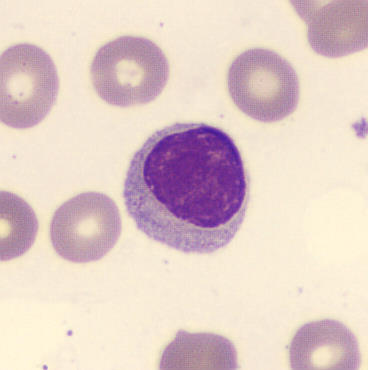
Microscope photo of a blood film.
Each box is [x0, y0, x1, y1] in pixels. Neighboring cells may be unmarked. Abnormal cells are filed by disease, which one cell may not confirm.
Lymphocyte: [122, 119, 252, 257]